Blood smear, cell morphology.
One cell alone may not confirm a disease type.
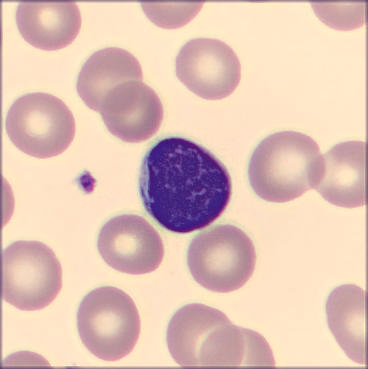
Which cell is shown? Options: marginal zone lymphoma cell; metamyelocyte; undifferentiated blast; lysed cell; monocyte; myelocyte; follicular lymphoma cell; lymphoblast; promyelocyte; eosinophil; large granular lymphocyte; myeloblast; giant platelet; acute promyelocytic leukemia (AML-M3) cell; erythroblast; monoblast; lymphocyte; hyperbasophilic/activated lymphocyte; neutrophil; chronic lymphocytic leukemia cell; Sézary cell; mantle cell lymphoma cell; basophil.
Chronic lymphocytic leukemia cell.